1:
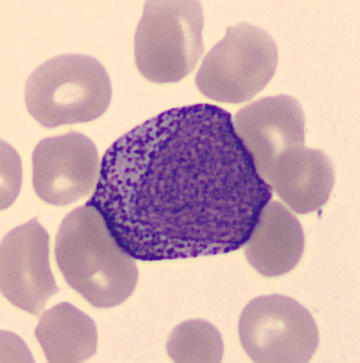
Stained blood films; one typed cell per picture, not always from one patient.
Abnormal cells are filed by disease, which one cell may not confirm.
Promyelocyte.
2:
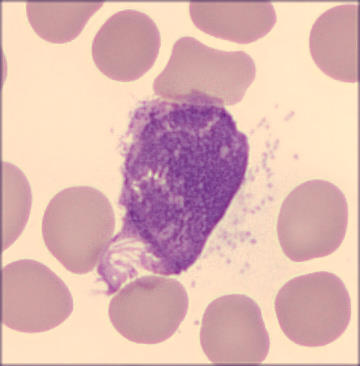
Lysed cell.
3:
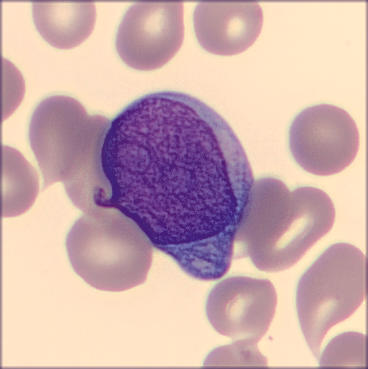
Myeloblast.